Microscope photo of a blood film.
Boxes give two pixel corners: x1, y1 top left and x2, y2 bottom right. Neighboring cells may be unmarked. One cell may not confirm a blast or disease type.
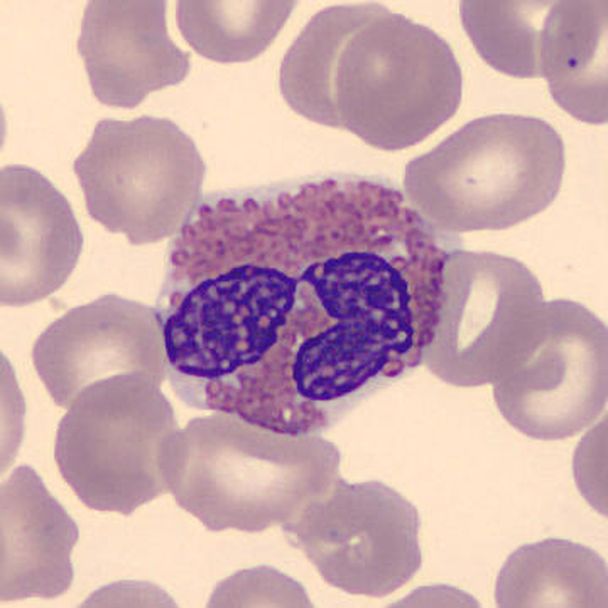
x1=156 y1=173 x2=449 y2=439: eosinophil